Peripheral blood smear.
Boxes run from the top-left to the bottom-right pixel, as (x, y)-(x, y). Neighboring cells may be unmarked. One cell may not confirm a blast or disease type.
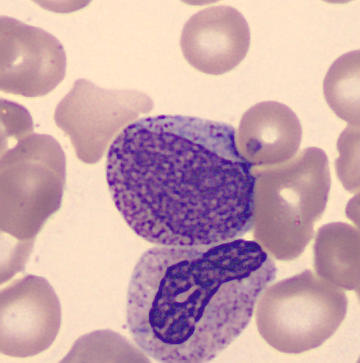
Myelocyte: (104, 110)-(254, 250)